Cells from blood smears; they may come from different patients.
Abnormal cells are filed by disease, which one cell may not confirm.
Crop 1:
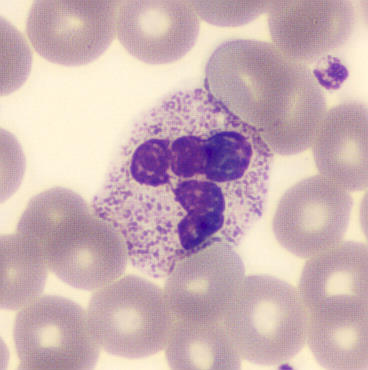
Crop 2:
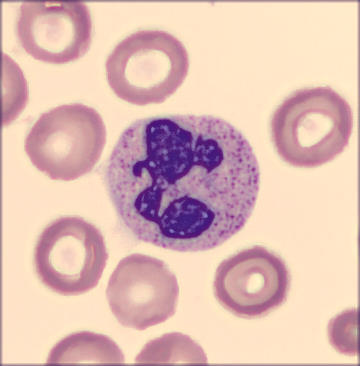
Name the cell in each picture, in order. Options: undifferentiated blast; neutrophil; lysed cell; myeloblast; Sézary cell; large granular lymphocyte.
Crop 1: neutrophil
Crop 2: neutrophil